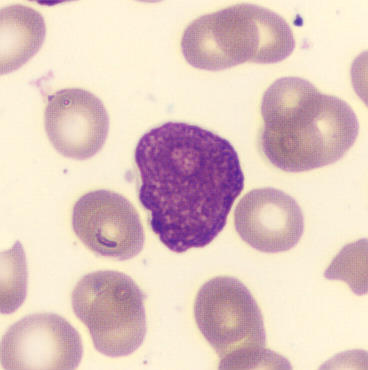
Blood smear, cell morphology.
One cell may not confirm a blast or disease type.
Lymphoblast.